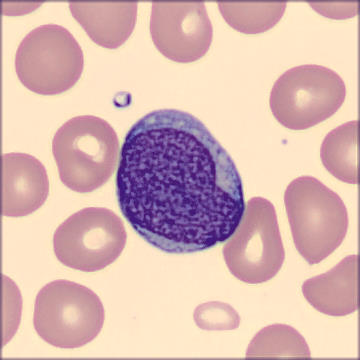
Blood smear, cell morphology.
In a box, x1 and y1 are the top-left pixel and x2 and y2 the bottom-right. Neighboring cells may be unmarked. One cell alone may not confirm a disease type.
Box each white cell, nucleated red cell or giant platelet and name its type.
Undifferentiated blast: x1=113 y1=107 x2=245 y2=255